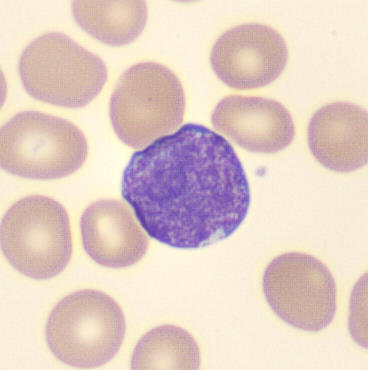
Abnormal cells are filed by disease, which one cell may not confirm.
Microscope photo of a blood film.
This is an undifferentiated blast.